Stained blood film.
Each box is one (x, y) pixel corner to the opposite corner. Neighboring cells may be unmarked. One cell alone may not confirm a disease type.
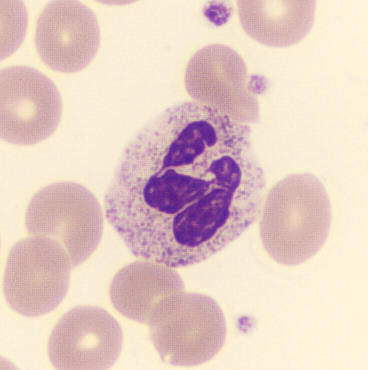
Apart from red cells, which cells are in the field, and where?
Neutrophil: (105, 99) to (265, 269)